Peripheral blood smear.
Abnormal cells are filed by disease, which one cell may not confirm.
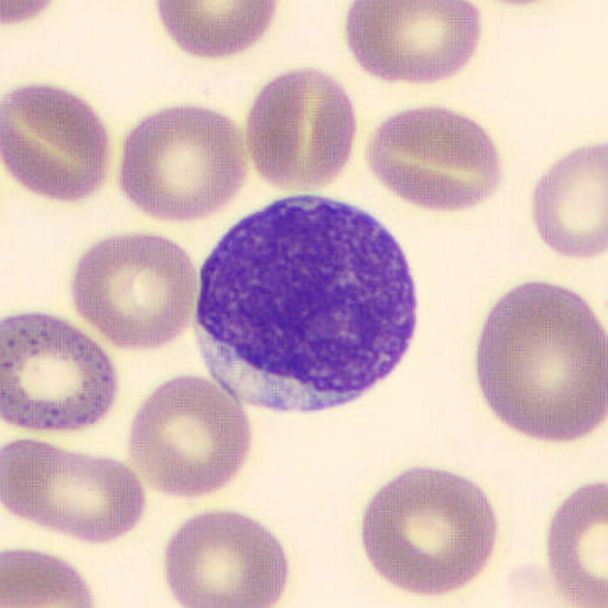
Cell type: undifferentiated blast.